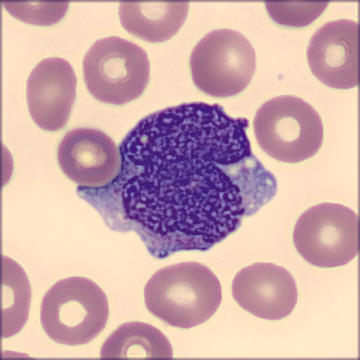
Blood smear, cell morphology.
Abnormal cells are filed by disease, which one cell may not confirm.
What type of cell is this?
This is an acute promyelocytic leukemia (AML-M3) cell.